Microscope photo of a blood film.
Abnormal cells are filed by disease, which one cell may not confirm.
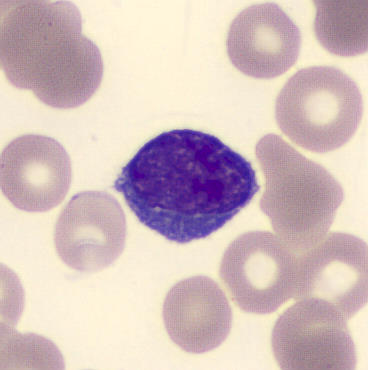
Lymphocyte.